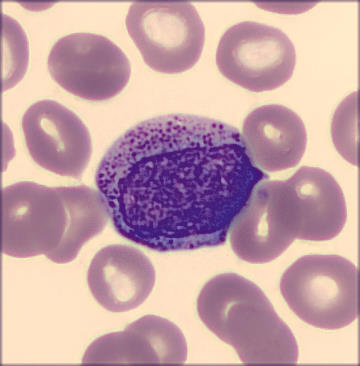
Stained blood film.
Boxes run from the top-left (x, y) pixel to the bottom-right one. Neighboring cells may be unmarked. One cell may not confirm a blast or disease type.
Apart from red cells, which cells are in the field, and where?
Myelocyte: (93, 111) to (260, 255)